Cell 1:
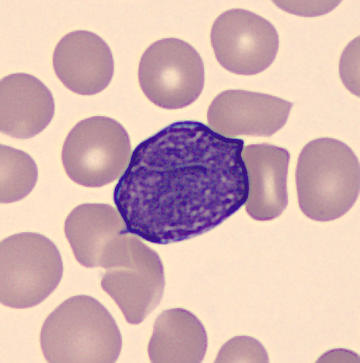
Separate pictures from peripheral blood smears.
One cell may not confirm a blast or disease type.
Lymphoblast.
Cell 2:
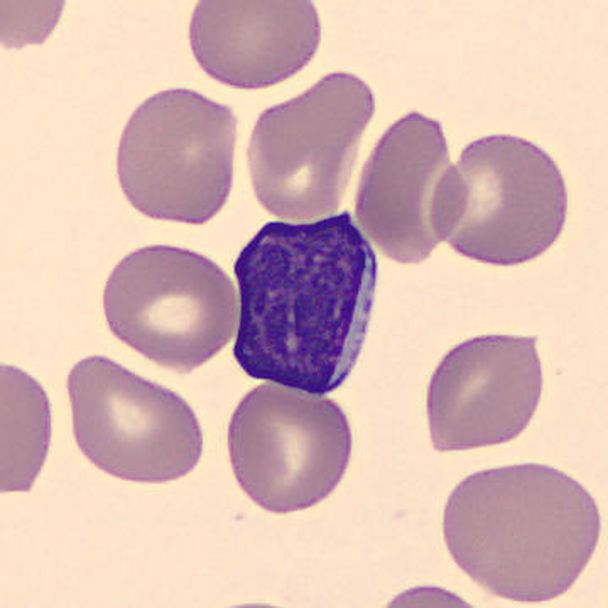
Chronic lymphocytic leukemia cell.